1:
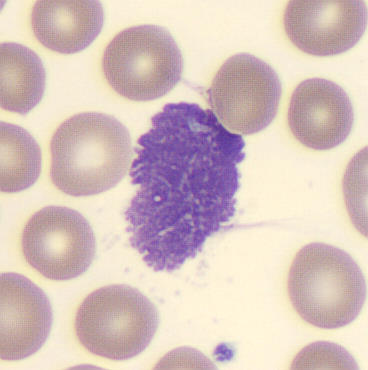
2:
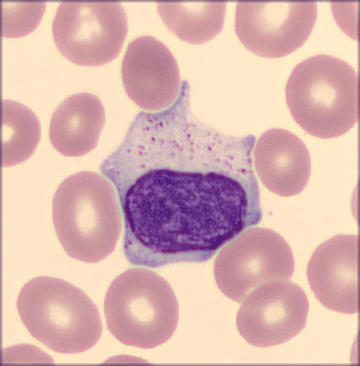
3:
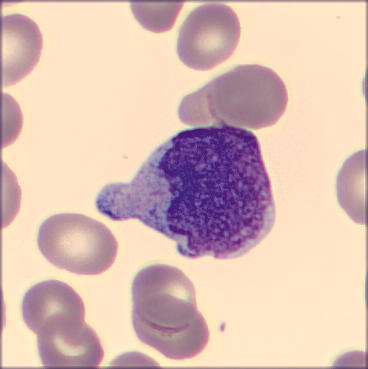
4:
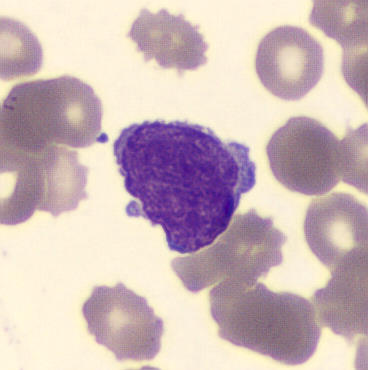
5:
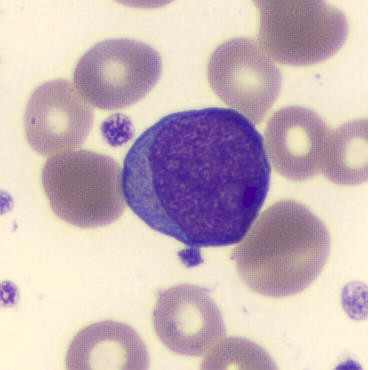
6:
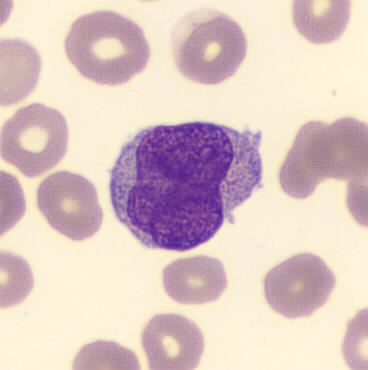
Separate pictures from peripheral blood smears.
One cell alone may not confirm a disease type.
1: lysed cell
2: large granular lymphocyte
3: acute promyelocytic leukemia (AML-M3) cell
4: acute promyelocytic leukemia (AML-M3) cell
5: myeloblast
6: acute promyelocytic leukemia (AML-M3) cell